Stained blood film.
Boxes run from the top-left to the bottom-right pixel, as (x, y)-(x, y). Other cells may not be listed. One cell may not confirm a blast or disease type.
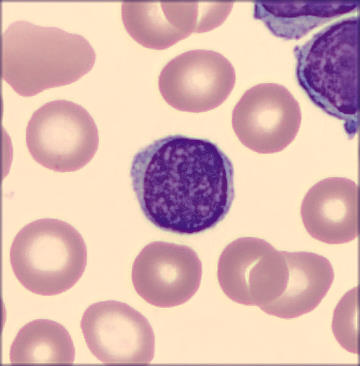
(128, 132)-(236, 236): chronic lymphocytic leukemia cell